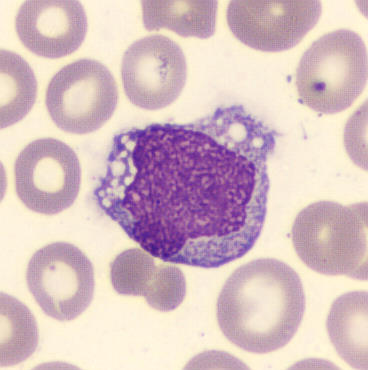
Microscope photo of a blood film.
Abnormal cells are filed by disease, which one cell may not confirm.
Monocyte.